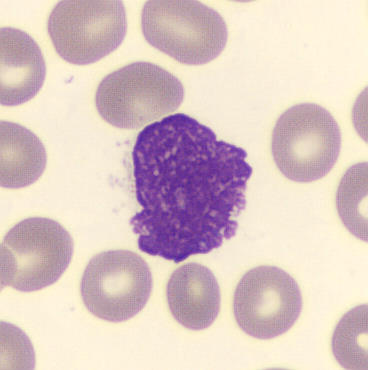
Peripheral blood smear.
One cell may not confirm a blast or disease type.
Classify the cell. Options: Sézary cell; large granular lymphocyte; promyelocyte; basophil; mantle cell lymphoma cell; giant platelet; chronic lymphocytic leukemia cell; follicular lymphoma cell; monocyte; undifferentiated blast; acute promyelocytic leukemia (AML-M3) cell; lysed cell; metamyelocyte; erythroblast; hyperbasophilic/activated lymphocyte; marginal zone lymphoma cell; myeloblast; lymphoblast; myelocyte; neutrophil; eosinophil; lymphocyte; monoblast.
Lysed cell.